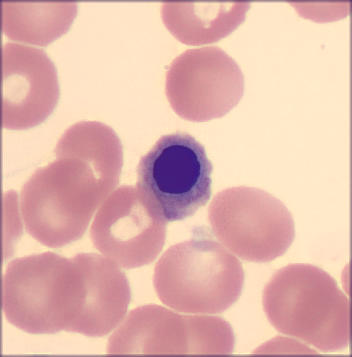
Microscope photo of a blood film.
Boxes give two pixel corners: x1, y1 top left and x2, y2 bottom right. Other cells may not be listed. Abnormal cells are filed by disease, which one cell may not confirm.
Erythroblast: x1=135 y1=130 x2=215 y2=220